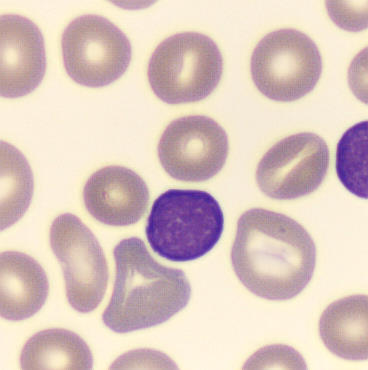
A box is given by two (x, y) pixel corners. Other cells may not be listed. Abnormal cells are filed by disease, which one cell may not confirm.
Stained blood film.
(144, 187)-(226, 263): follicular lymphoma cell